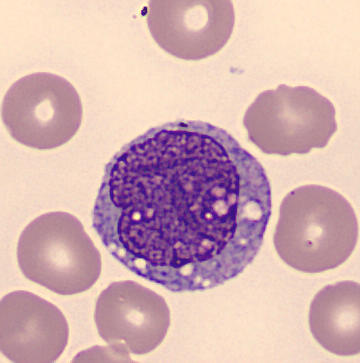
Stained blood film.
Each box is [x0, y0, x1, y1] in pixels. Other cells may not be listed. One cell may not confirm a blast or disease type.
Monoblast: [89, 116, 272, 293]